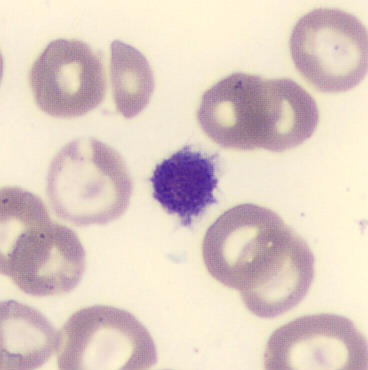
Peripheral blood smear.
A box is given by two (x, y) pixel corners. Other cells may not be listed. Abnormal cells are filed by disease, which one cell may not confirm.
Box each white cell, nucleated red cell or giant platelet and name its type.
Giant platelet: (148, 146)-(223, 227)